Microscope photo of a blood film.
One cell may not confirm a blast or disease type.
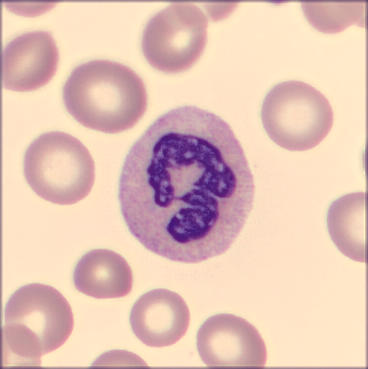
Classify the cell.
Neutrophil.